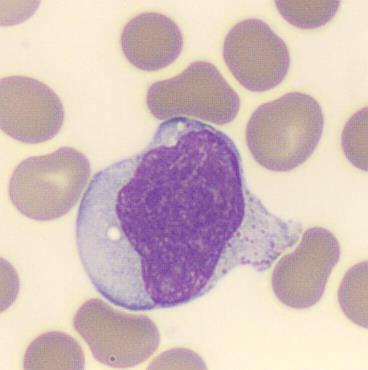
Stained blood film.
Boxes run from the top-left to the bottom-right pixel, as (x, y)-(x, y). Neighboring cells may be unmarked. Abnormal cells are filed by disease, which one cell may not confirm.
Large granular lymphocyte: (74, 114)-(290, 314)